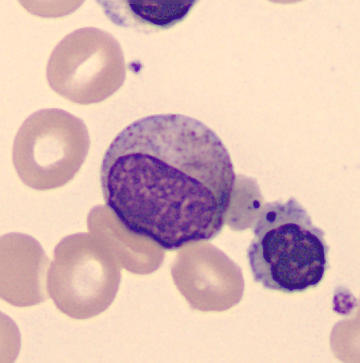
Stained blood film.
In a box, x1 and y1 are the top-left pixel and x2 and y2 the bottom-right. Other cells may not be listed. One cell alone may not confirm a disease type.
Myelocyte: x1=98 y1=112 x2=235 y2=257
Erythroblast: x1=236 y1=186 x2=338 y2=325